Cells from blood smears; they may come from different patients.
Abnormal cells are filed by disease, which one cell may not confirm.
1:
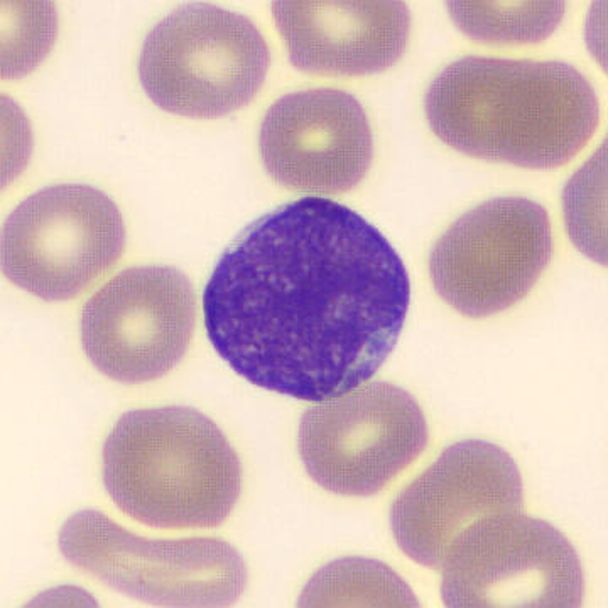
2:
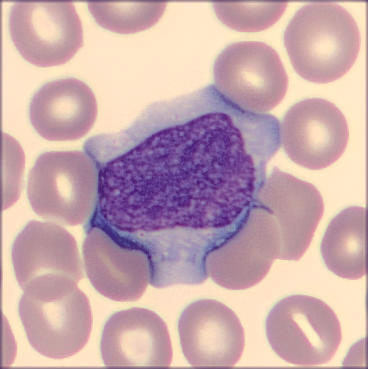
1: myeloblast
2: hyperbasophilic/activated lymphocyte